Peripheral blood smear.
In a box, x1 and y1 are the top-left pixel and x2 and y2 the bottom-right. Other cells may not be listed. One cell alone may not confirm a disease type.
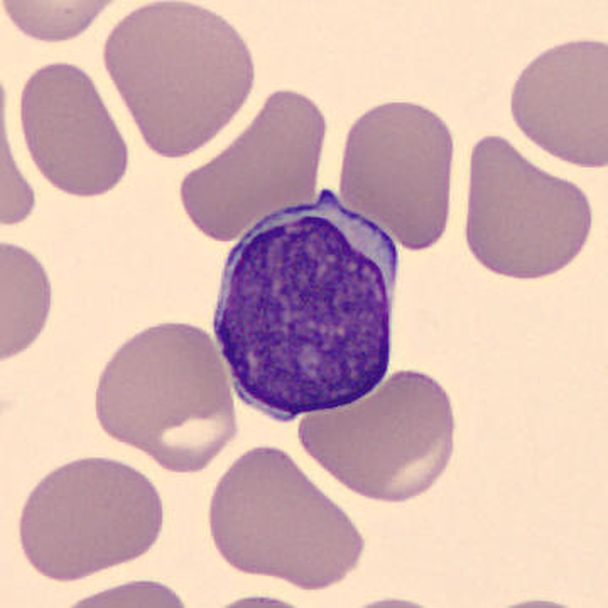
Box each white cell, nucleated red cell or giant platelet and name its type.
Chronic lymphocytic leukemia cell: x1=212 y1=191 x2=400 y2=424